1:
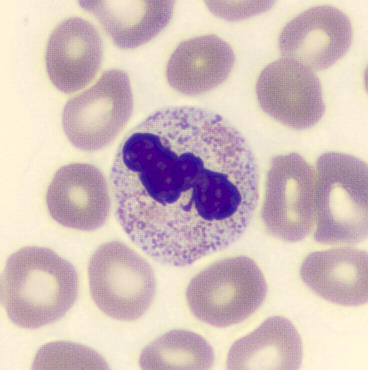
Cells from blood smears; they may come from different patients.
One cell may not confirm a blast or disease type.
Neutrophil.
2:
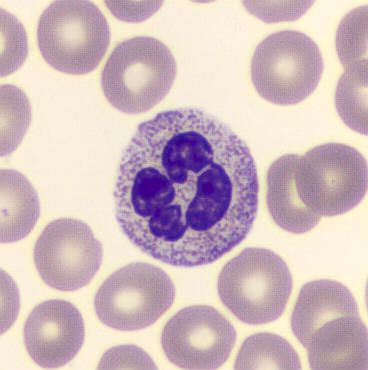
Neutrophil.
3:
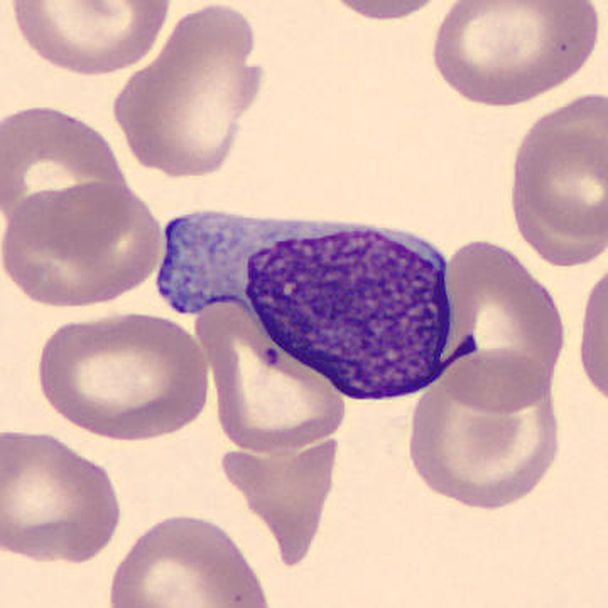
Myeloblast.